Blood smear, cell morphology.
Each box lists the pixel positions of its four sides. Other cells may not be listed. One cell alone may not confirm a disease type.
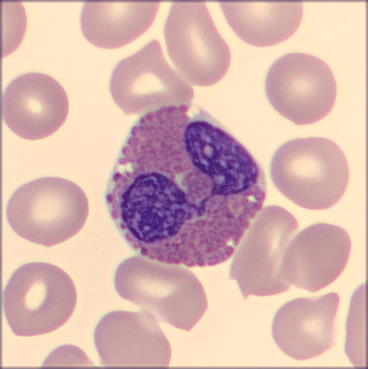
Eosinophil: left=102, top=105, right=266, bottom=268